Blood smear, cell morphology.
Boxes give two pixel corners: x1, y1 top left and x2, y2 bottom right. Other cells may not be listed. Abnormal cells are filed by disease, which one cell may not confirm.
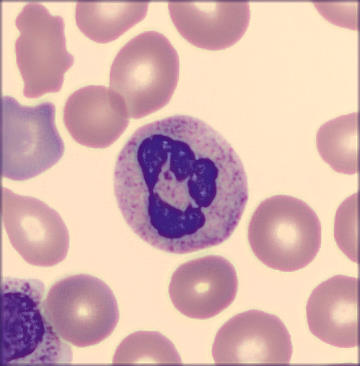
Neutrophil: x1=111 y1=115 x2=249 y2=257